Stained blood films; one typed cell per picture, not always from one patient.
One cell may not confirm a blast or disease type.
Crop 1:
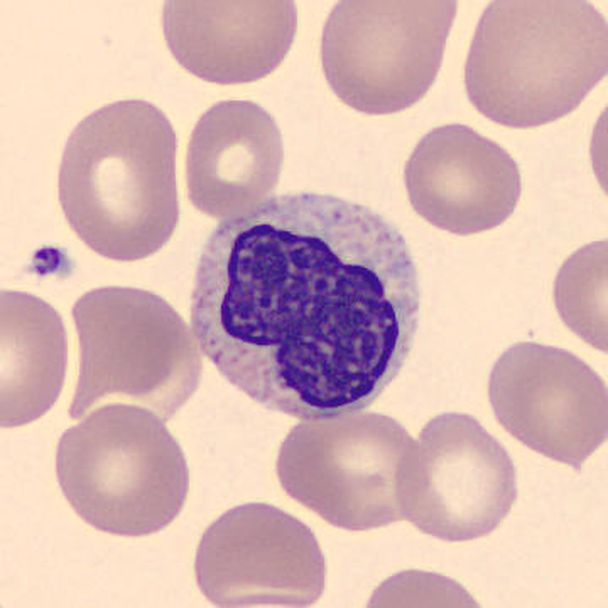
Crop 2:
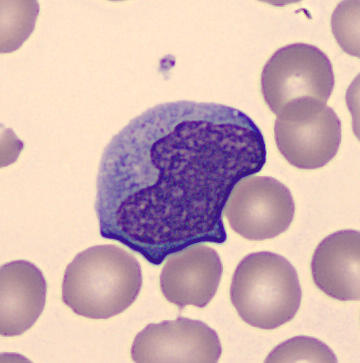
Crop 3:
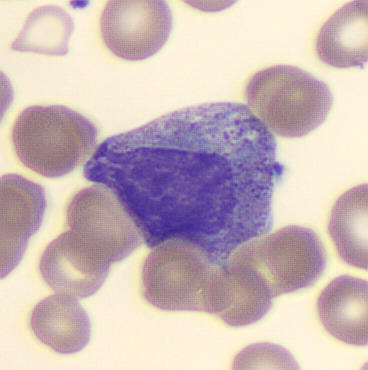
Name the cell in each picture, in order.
Crop 1: metamyelocyte
Crop 2: hyperbasophilic/activated lymphocyte
Crop 3: myelocyte